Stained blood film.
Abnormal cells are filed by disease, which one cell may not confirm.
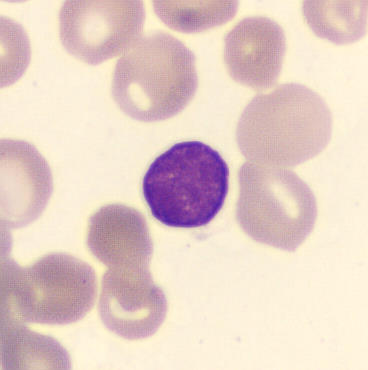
Classified as a follicular lymphoma cell.